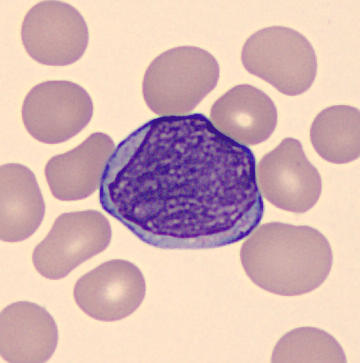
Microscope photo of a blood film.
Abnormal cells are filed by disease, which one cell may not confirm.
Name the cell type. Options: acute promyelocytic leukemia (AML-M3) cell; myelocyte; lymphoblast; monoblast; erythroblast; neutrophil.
The cell is a lymphoblast.